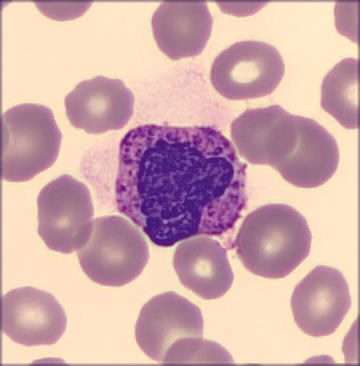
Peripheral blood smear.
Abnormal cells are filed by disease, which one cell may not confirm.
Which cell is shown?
Basophil.